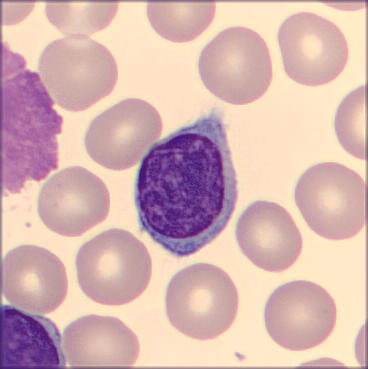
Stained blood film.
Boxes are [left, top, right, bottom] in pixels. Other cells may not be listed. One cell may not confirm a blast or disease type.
[0, 60, 64, 176]: lysed cell
[132, 109, 239, 258]: chronic lymphocytic leukemia cell